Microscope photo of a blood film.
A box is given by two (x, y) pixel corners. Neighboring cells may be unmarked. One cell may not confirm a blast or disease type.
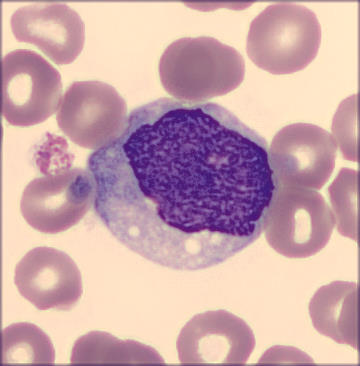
(84, 96)-(275, 273): monocyte